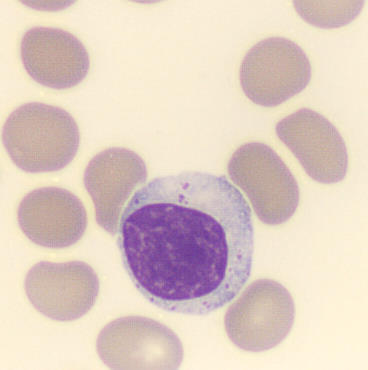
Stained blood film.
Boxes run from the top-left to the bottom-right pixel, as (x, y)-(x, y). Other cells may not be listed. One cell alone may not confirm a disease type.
Large granular lymphocyte: (118, 169)-(257, 318)